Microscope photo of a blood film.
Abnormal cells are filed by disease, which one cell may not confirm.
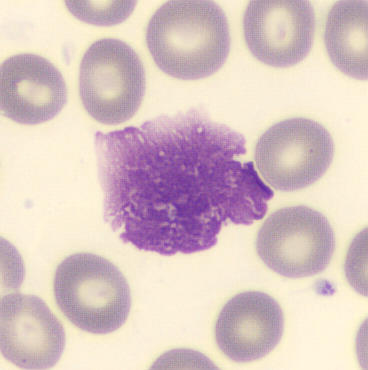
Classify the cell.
This is a lysed cell.